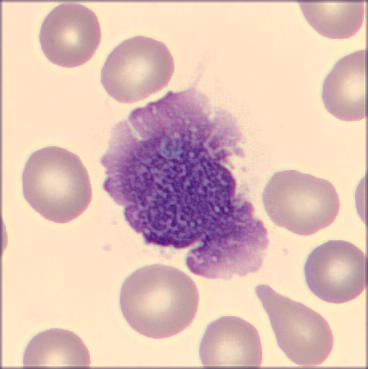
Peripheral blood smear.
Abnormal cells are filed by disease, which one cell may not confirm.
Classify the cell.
Lysed cell.